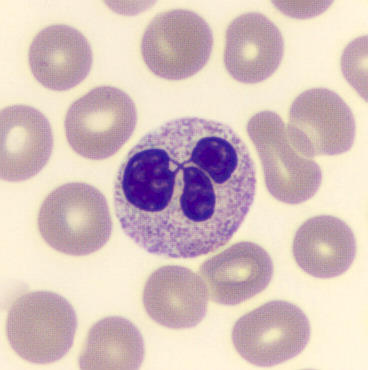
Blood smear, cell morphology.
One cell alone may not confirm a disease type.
Neutrophil.